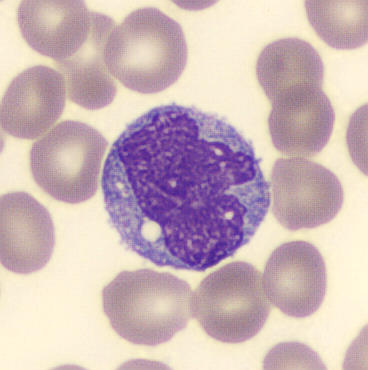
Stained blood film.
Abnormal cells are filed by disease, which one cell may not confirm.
Cell type: monocyte.